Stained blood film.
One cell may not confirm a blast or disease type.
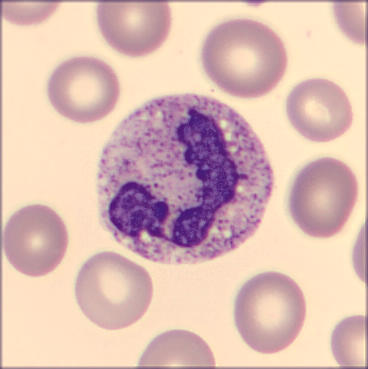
This is a neutrophil.